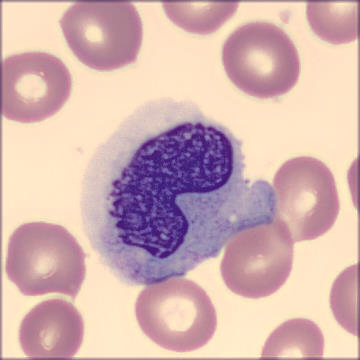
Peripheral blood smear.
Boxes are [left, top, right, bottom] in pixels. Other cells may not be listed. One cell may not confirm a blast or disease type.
[81, 95, 248, 287]: monocyte